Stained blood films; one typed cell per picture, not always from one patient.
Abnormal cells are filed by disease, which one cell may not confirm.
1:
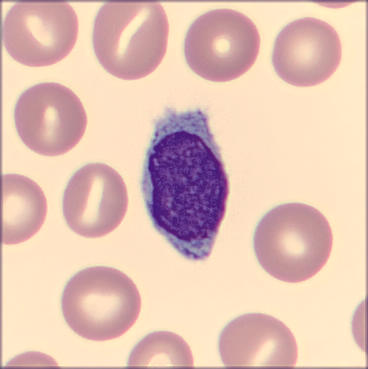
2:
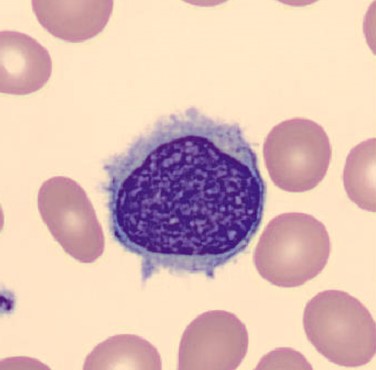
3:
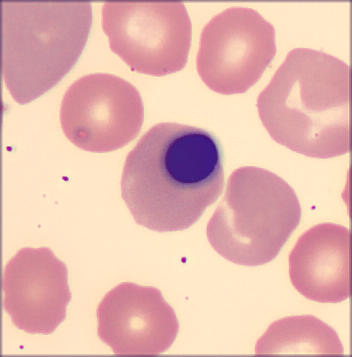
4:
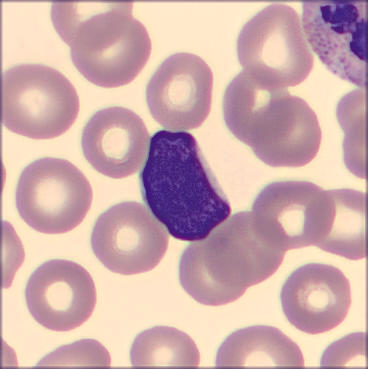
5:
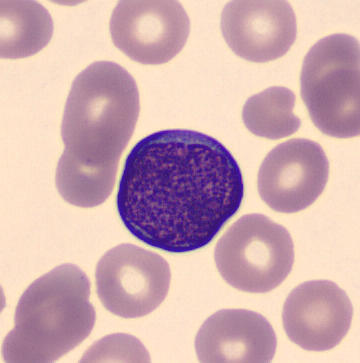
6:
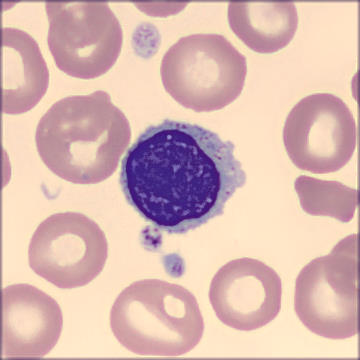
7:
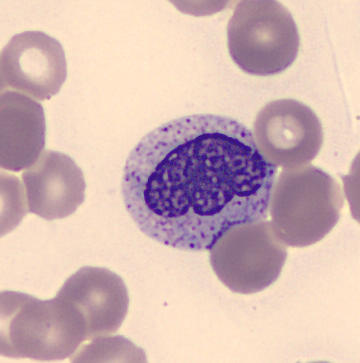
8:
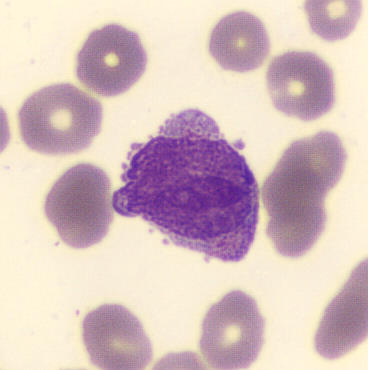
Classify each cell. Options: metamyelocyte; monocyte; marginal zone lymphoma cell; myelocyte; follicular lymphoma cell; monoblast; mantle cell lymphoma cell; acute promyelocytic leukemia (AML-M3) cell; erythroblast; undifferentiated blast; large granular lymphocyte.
1: marginal zone lymphoma cell
2: mantle cell lymphoma cell
3: erythroblast
4: follicular lymphoma cell
5: undifferentiated blast
6: large granular lymphocyte
7: metamyelocyte
8: acute promyelocytic leukemia (AML-M3) cell